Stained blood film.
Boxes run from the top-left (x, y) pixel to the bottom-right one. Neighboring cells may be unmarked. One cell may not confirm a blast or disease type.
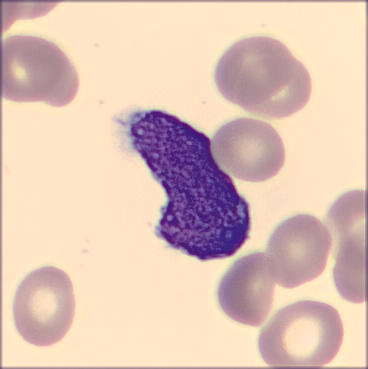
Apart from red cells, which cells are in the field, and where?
Acute promyelocytic leukemia (AML-M3) cell: (126, 106) to (252, 262)